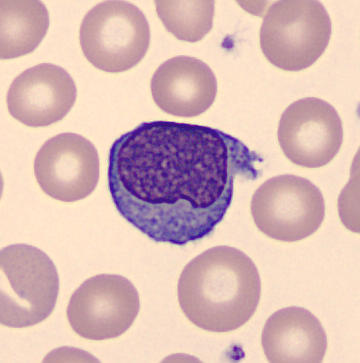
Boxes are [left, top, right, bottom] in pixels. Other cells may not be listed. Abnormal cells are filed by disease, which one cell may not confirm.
Stained blood film.
Hyperbasophilic/activated lymphocyte: [102, 119, 256, 247]